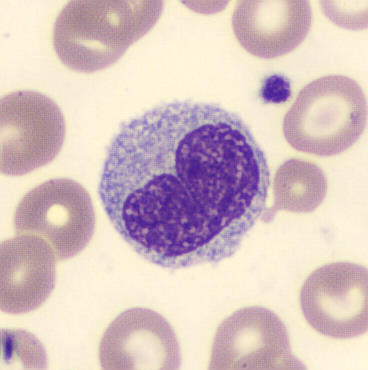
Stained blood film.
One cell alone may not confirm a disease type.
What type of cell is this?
Monocyte.